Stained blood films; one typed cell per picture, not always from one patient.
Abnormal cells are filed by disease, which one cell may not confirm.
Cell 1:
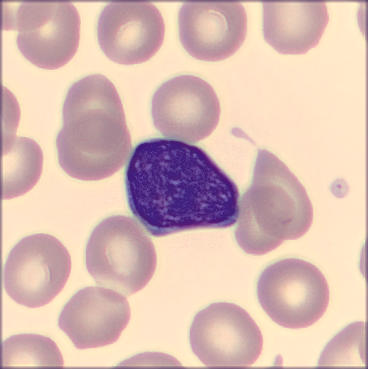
Chronic lymphocytic leukemia cell.
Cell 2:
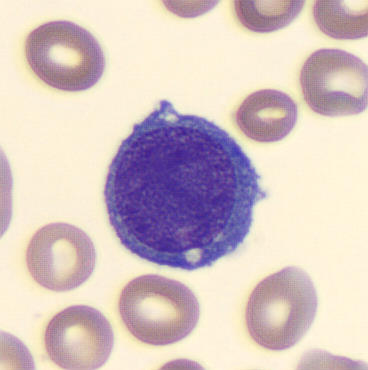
Monoblast.
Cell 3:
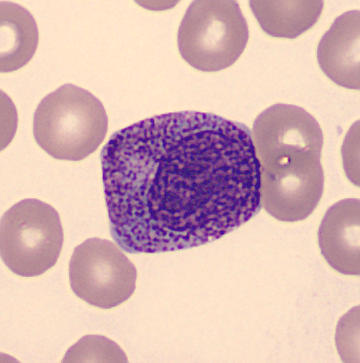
Promyelocyte.